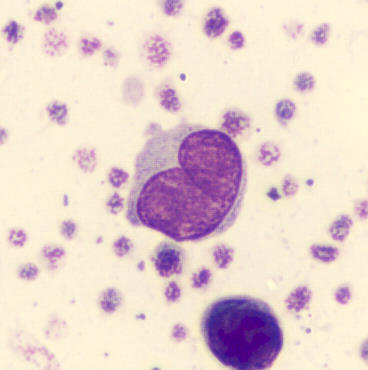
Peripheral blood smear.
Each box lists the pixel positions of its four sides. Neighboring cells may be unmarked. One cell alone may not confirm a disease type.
Sézary cell: left=128, top=118, right=248, bottom=241